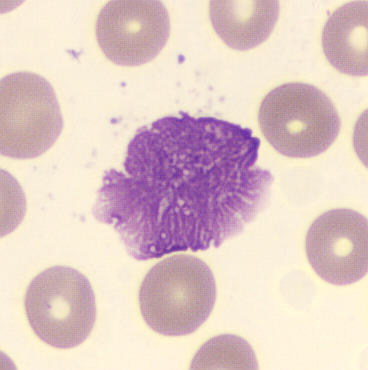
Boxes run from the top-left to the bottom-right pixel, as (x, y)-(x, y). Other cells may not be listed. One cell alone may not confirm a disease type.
Microscope photo of a blood film.
Lysed cell: (93, 110)-(270, 263)